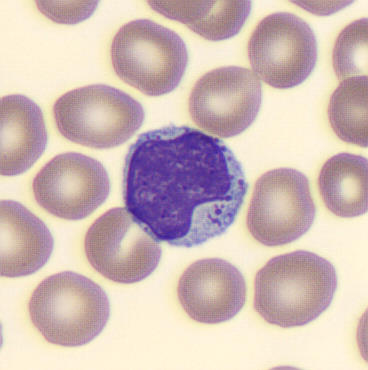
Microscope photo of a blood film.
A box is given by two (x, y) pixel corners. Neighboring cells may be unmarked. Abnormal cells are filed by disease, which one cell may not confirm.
Large granular lymphocyte: (120, 121)-(251, 250)